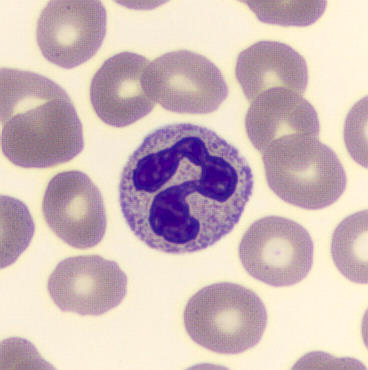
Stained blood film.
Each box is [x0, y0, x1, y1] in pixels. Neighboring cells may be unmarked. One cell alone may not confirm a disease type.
Neutrophil: [115, 119, 256, 259]